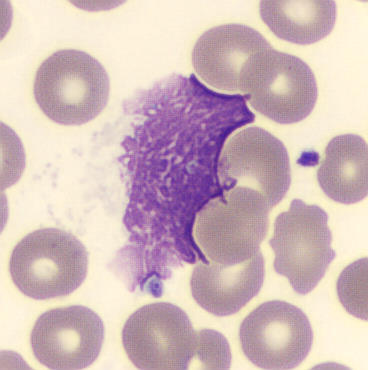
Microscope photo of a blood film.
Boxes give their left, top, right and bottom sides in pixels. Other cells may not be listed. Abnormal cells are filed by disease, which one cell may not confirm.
Lysed cell: left=113, top=70, right=257, bottom=293